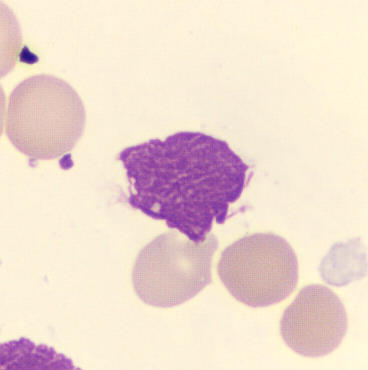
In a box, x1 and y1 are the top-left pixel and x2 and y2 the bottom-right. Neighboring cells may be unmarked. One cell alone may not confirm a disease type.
Blood smear, cell morphology.
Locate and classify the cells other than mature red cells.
Lysed cell: x1=117 y1=128 x2=253 y2=241